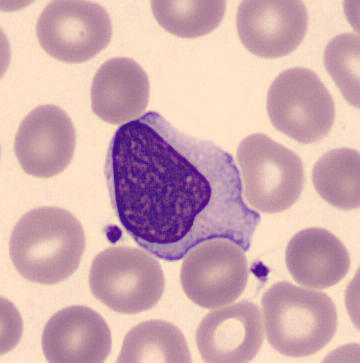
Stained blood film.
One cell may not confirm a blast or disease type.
Classified as a hyperbasophilic/activated lymphocyte.